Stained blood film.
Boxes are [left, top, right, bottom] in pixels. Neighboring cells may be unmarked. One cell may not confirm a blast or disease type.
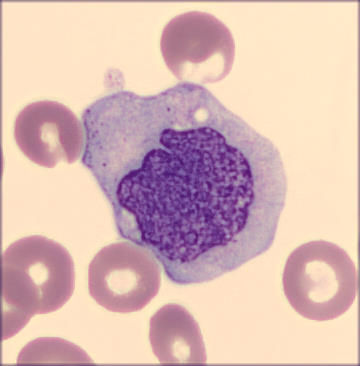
Monocyte: [80, 81, 285, 285]